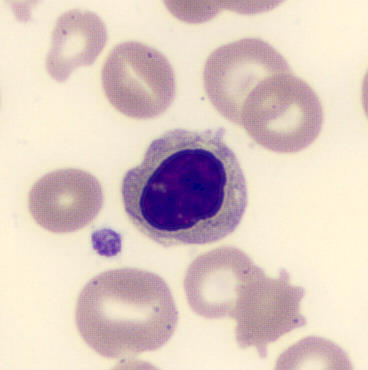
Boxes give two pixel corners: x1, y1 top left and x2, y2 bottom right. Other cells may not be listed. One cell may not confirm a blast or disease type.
Peripheral blood smear.
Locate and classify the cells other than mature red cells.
Erythroblast: x1=121 y1=126 x2=250 y2=248